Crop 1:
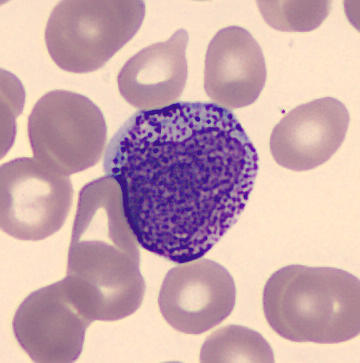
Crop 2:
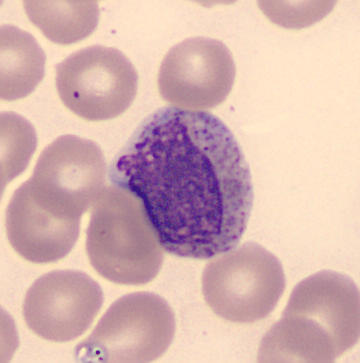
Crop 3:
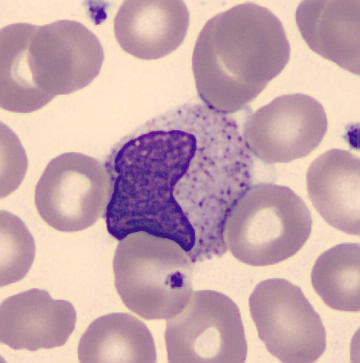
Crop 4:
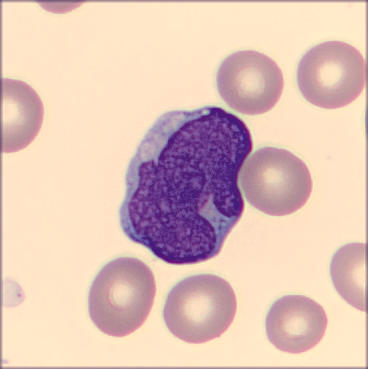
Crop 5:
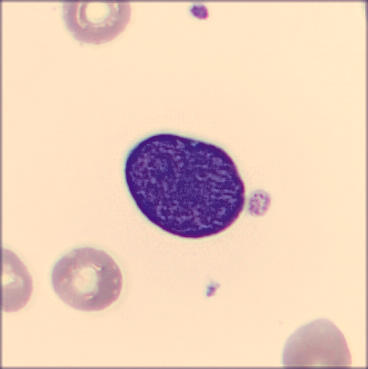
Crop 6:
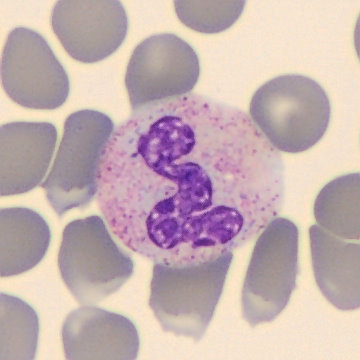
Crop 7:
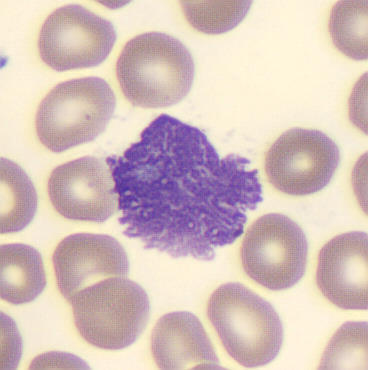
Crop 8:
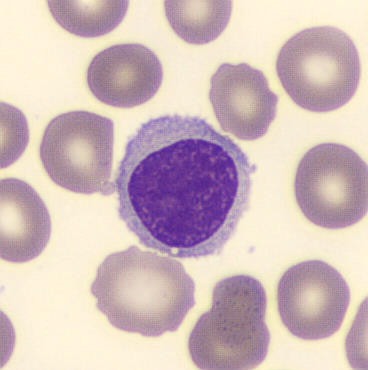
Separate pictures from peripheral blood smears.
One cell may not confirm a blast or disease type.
Crop 1: myelocyte
Crop 2: myelocyte
Crop 3: metamyelocyte
Crop 4: lymphoblast
Crop 5: lymphoblast
Crop 6: neutrophil
Crop 7: lysed cell
Crop 8: lymphocyte